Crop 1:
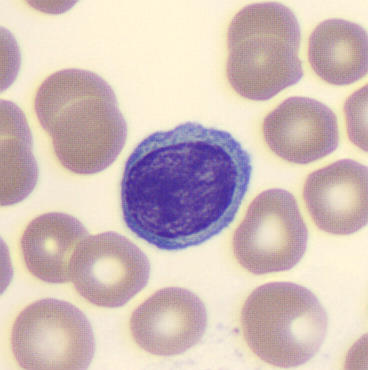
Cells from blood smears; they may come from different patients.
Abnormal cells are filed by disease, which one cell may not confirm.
Chronic lymphocytic leukemia cell.
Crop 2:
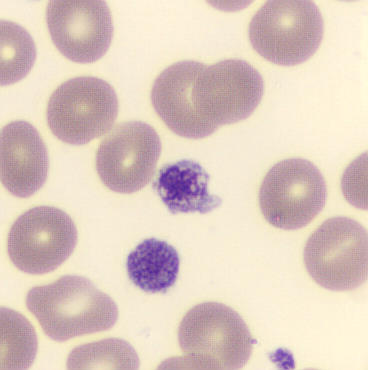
Giant platelet.
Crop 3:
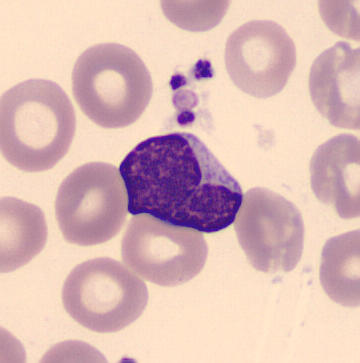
Chronic lymphocytic leukemia cell.
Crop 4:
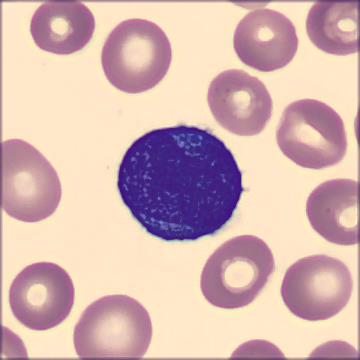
Acute promyelocytic leukemia (AML-M3) cell.
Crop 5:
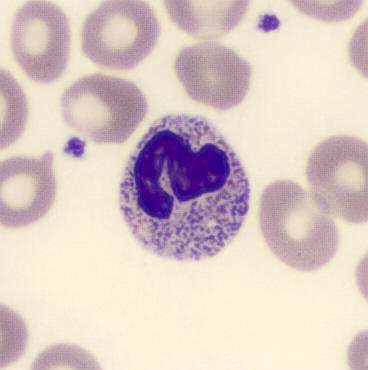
Neutrophil.
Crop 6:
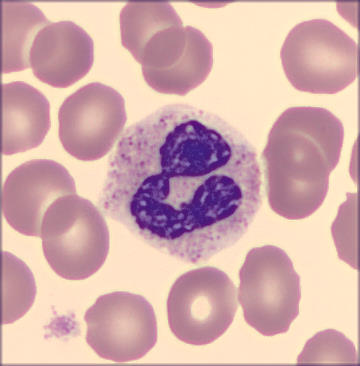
Neutrophil.